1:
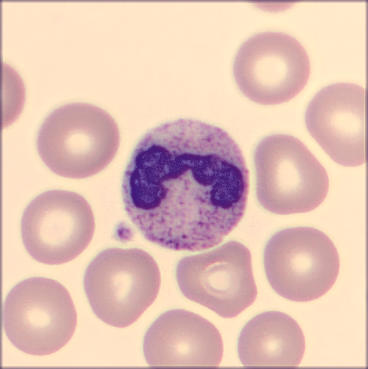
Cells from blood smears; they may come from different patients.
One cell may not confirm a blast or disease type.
Neutrophil.
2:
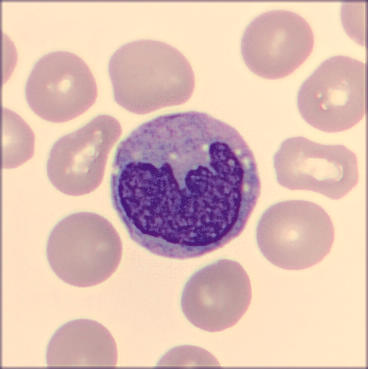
Monocyte.
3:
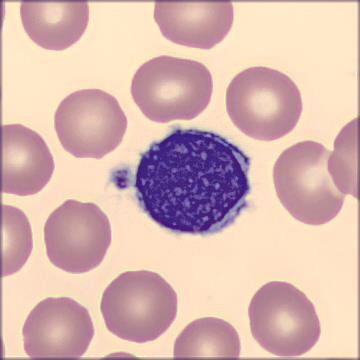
Chronic lymphocytic leukemia cell.
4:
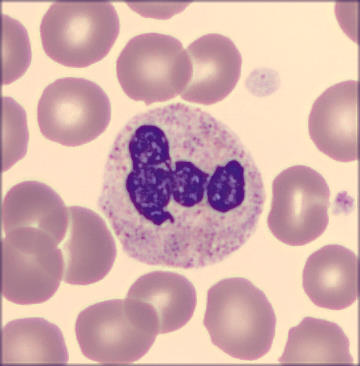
Neutrophil.